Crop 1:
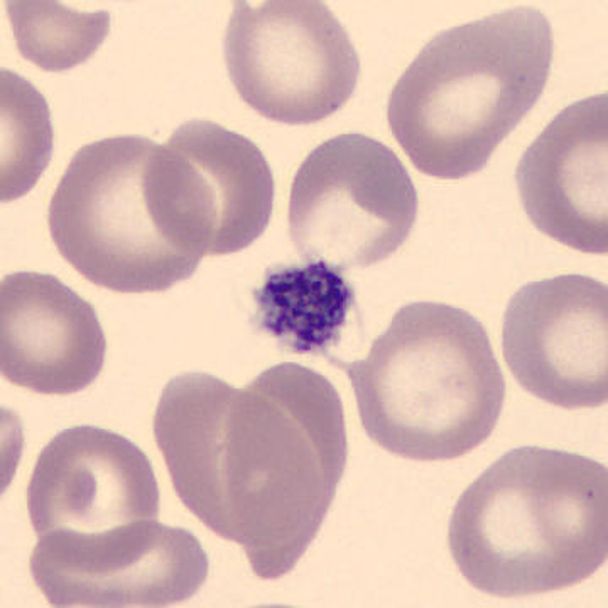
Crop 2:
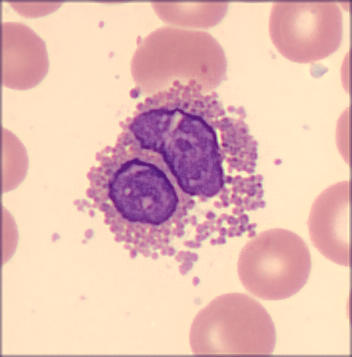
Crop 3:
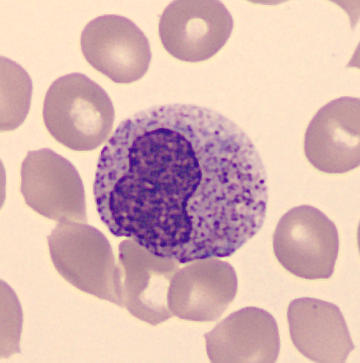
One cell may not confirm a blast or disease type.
Separate pictures from peripheral blood smears.
Crop 1: giant platelet
Crop 2: eosinophil
Crop 3: metamyelocyte